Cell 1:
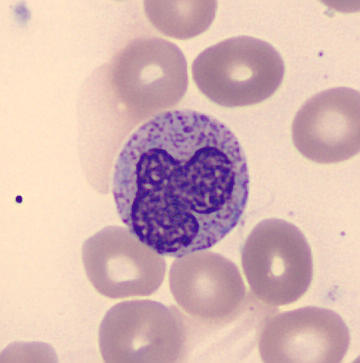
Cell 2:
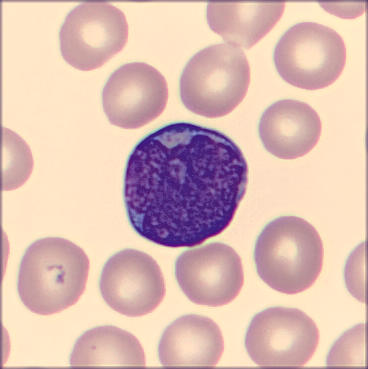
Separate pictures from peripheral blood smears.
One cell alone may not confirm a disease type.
Cell 1: metamyelocyte
Cell 2: lymphoblast